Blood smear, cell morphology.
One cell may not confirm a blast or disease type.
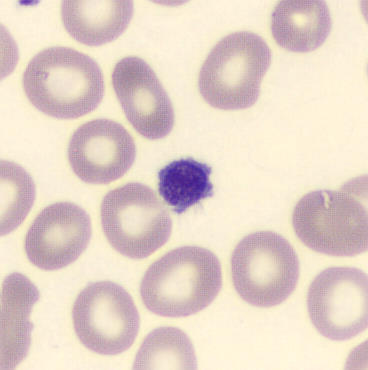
Classified as a giant platelet.